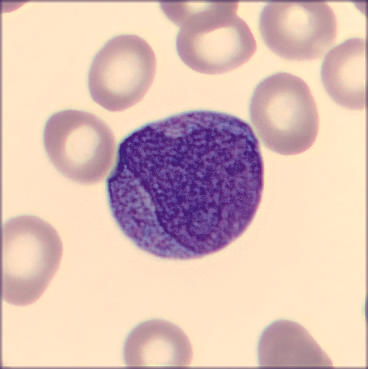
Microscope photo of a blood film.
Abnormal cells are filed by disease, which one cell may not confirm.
Classified as an acute promyelocytic leukemia (AML-M3) cell.